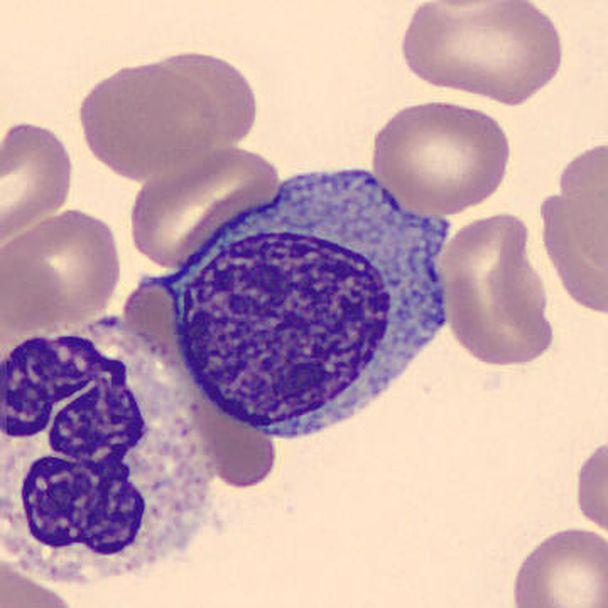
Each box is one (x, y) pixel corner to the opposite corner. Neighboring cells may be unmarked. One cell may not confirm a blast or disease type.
Stained blood film.
Neutrophil: (5, 320) to (193, 572)
Monoblast: (133, 161) to (448, 477)